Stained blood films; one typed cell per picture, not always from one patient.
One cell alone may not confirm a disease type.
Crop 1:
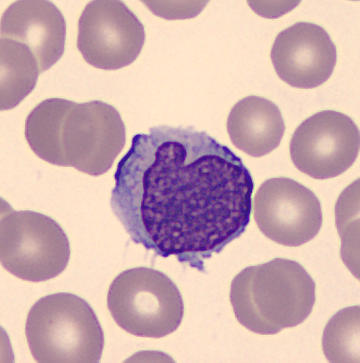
Hyperbasophilic/activated lymphocyte.
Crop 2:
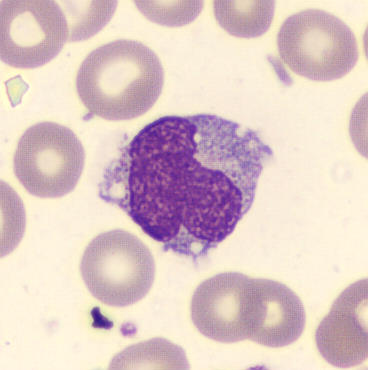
Monocyte.
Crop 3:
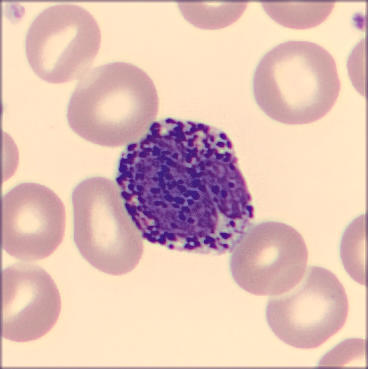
Basophil.
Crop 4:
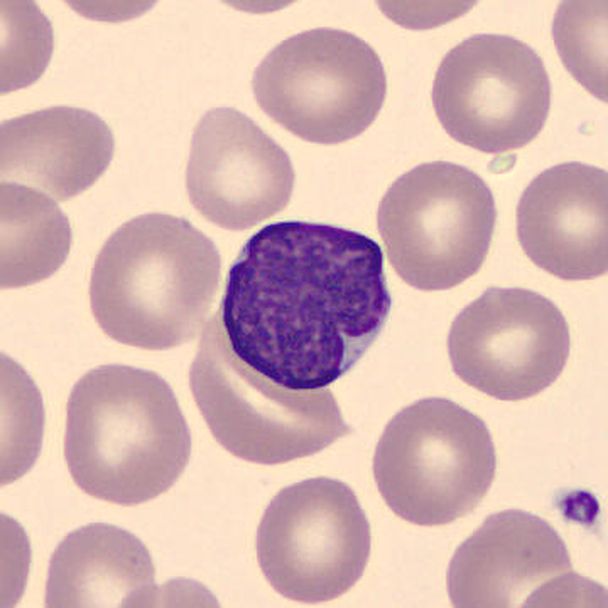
Follicular lymphoma cell.
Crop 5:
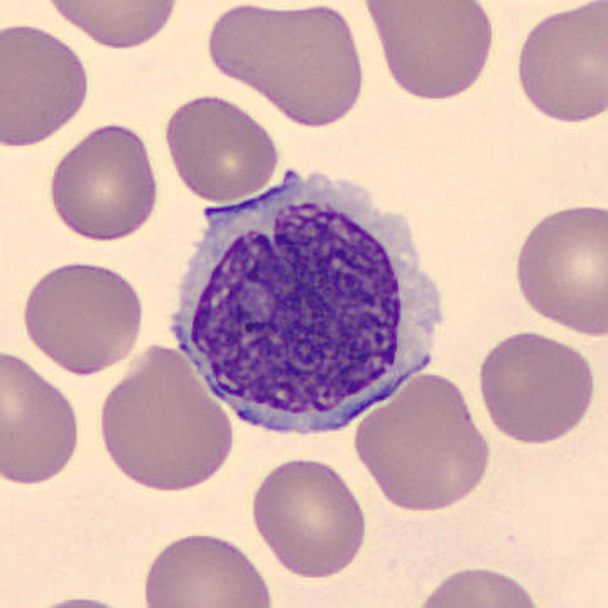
Marginal zone lymphoma cell.
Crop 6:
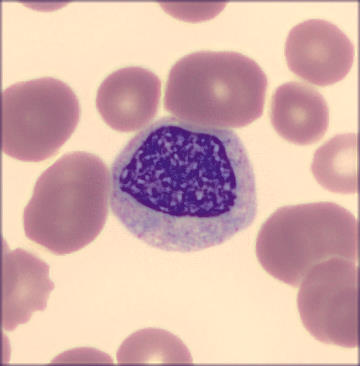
Myelocyte.